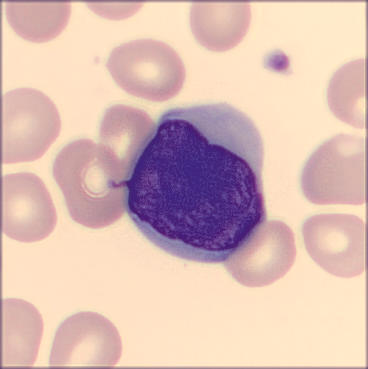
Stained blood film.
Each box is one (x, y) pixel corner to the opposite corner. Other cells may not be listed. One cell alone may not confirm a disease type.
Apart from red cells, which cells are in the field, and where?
Sézary cell: (122, 102) to (267, 266)